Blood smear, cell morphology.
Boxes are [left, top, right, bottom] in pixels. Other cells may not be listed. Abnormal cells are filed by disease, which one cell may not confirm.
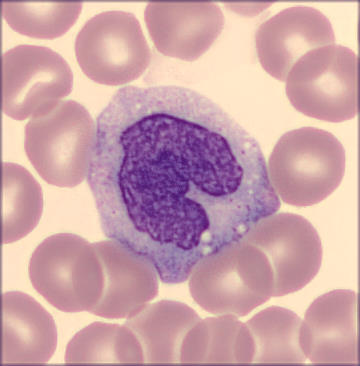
Monocyte: [88, 85, 273, 285]